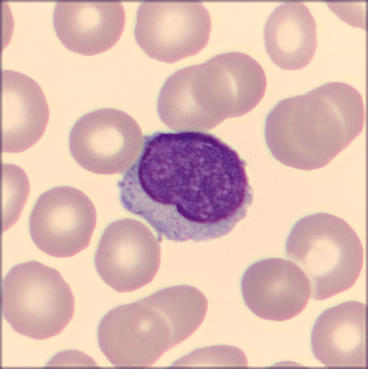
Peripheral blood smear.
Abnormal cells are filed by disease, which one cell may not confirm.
Classified as a lymphocyte.